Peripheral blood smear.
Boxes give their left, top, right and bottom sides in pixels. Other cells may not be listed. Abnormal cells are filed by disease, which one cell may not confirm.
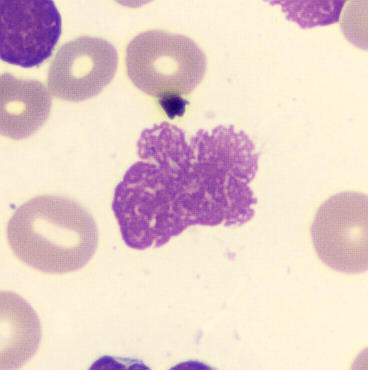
left=109, top=120, right=261, bottom=251: lysed cell